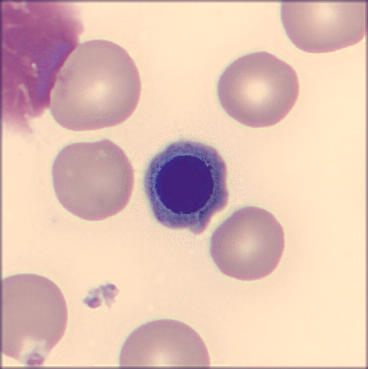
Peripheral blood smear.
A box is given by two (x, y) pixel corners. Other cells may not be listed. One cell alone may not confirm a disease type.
(141, 136)-(230, 233): erythroblast